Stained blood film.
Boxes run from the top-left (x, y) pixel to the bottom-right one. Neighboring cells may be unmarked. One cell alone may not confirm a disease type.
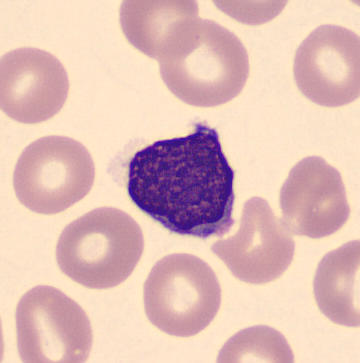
(115, 119) to (239, 241): marginal zone lymphoma cell